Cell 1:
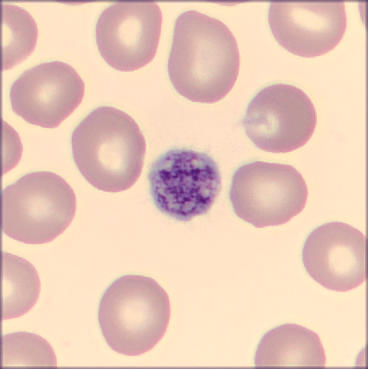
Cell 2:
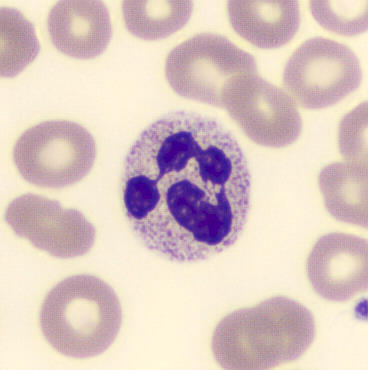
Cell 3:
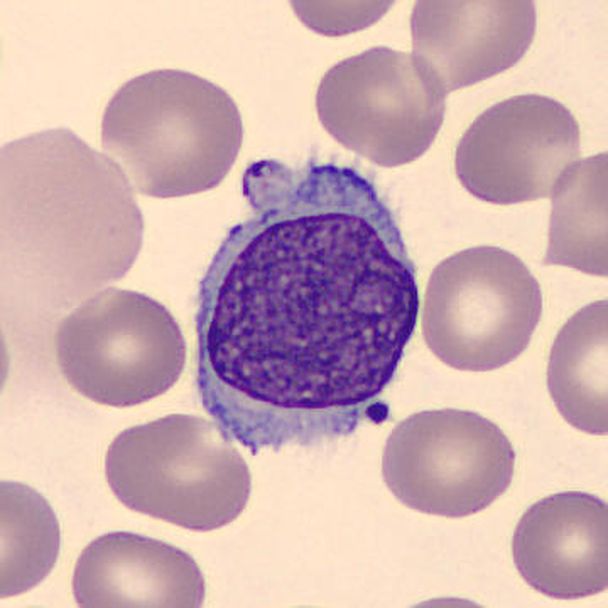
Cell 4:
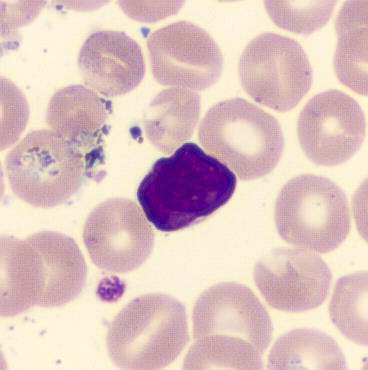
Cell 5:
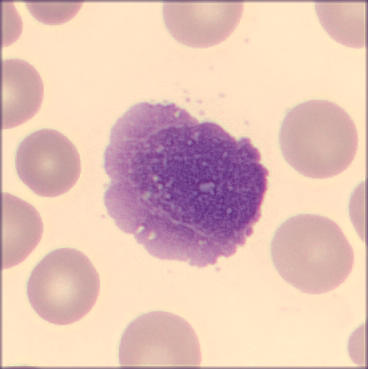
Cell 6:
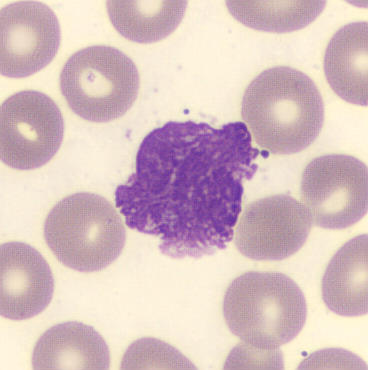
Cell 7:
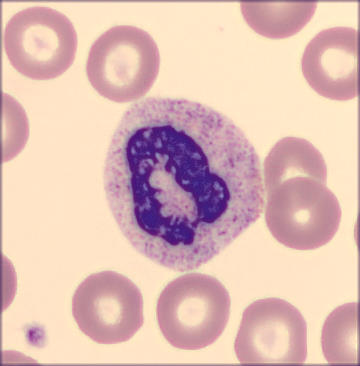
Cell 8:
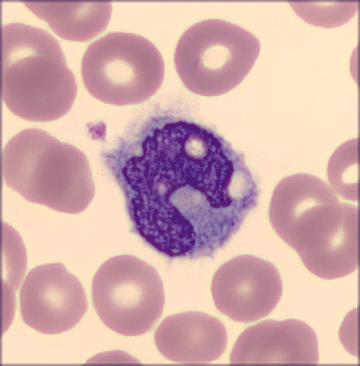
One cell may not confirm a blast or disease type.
Separate pictures from peripheral blood smears.
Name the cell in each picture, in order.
Cell 1: giant platelet
Cell 2: neutrophil
Cell 3: marginal zone lymphoma cell
Cell 4: follicular lymphoma cell
Cell 5: lysed cell
Cell 6: lysed cell
Cell 7: neutrophil
Cell 8: monocyte